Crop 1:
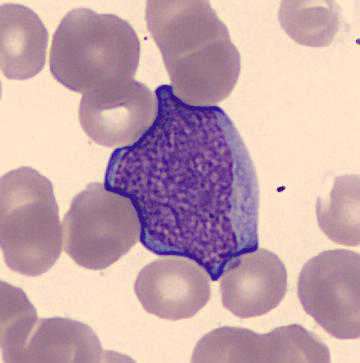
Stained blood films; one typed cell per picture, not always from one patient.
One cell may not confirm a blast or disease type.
Hyperbasophilic/activated lymphocyte.
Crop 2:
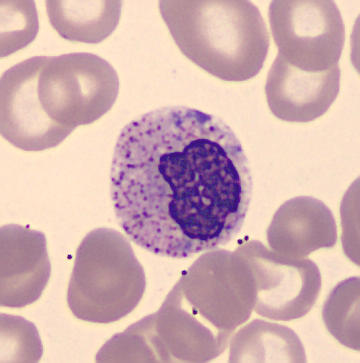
Metamyelocyte.
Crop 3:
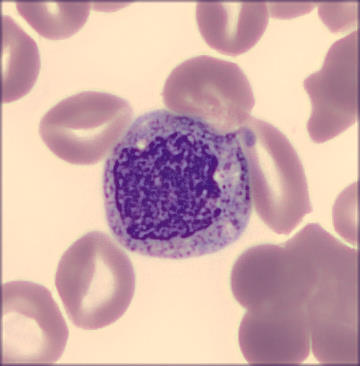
Myelocyte.
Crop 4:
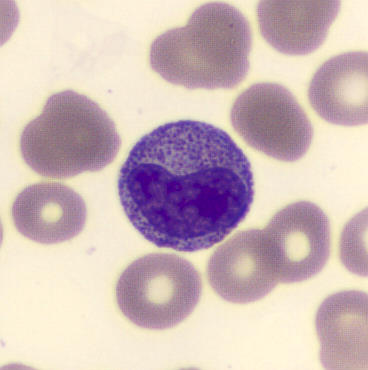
Metamyelocyte.